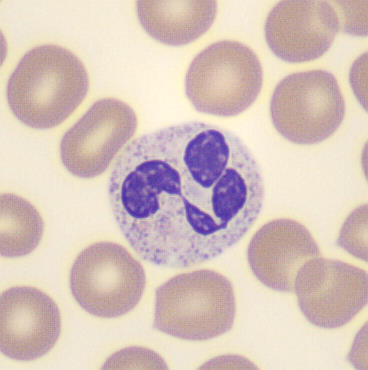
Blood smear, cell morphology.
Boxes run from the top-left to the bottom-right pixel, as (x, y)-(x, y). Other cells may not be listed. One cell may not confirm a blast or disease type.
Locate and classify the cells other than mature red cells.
Neutrophil: (106, 117)-(266, 269)